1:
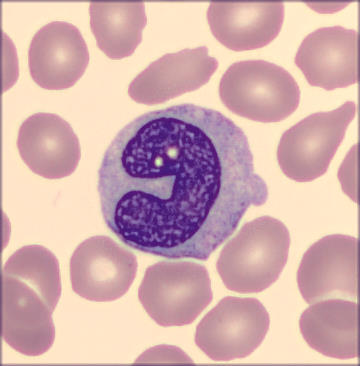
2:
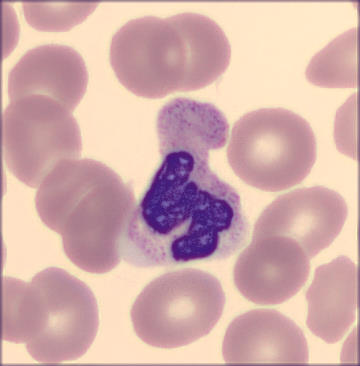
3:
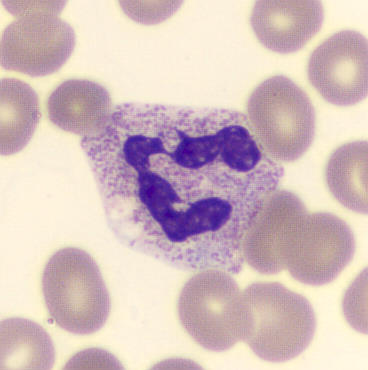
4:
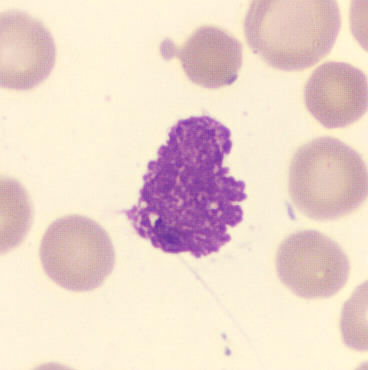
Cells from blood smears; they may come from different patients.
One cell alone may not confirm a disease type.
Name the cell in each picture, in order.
1: monocyte
2: neutrophil
3: neutrophil
4: lysed cell